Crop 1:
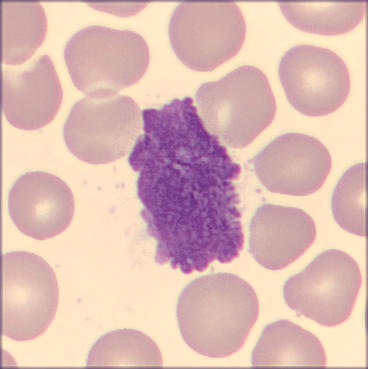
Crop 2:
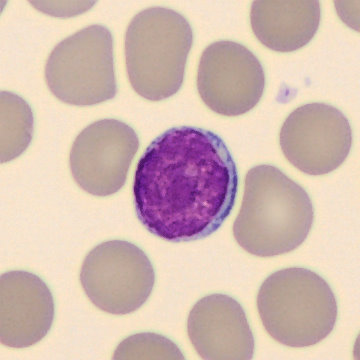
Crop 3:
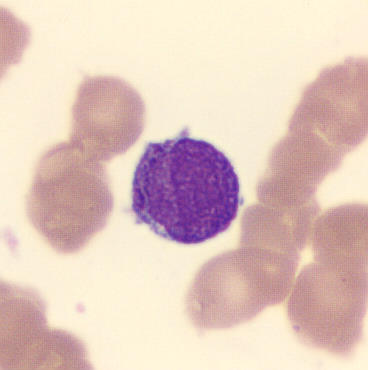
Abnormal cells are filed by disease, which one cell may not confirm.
Separate pictures from peripheral blood smears.
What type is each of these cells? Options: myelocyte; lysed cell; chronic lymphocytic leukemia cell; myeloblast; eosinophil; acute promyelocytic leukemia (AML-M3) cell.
Crop 1: lysed cell
Crop 2: chronic lymphocytic leukemia cell
Crop 3: acute promyelocytic leukemia (AML-M3) cell